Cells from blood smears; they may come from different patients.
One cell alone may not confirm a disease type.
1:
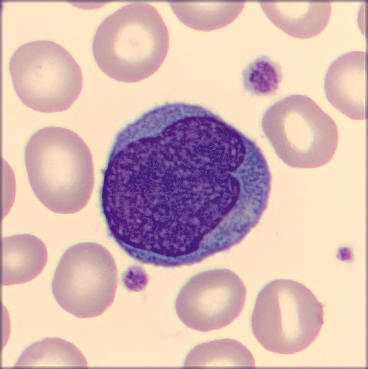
Sézary cell.
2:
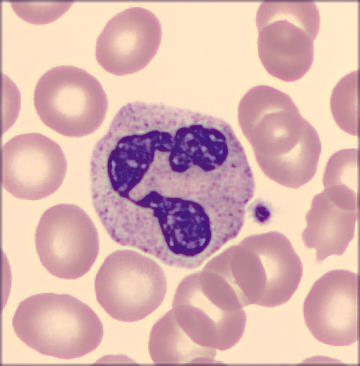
Neutrophil.
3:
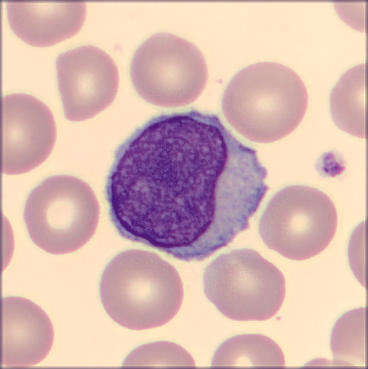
Marginal zone lymphoma cell.
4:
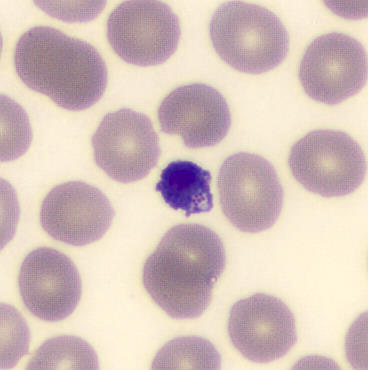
Giant platelet.